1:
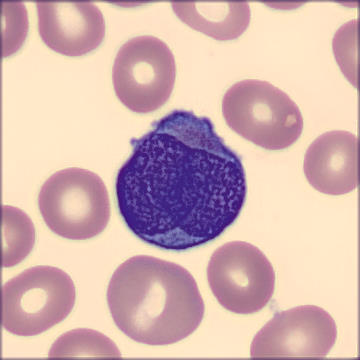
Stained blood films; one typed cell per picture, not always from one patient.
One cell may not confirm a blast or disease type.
Acute promyelocytic leukemia (AML-M3) cell.
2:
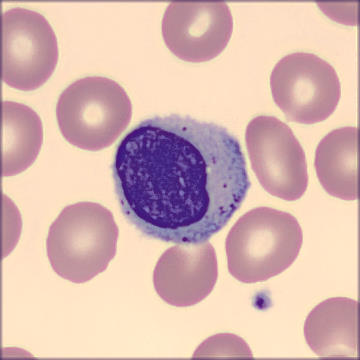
Large granular lymphocyte.
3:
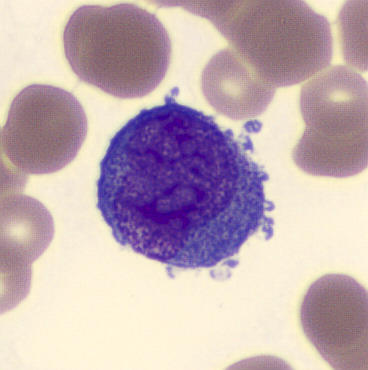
Monoblast.
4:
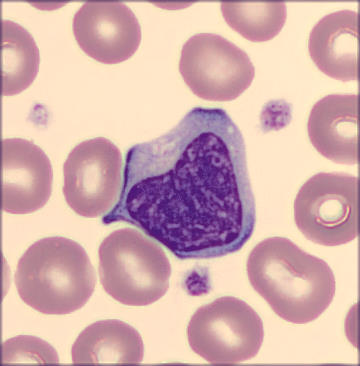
Hyperbasophilic/activated lymphocyte.
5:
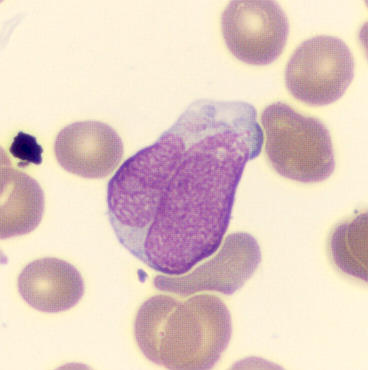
Acute promyelocytic leukemia (AML-M3) cell.
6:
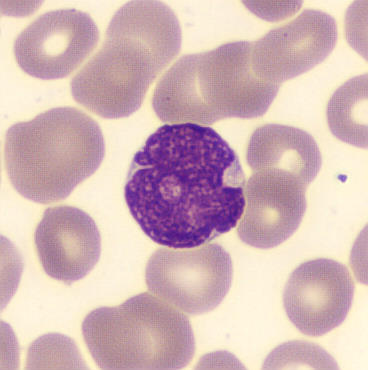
Myeloblast.